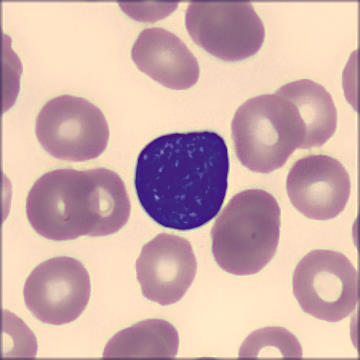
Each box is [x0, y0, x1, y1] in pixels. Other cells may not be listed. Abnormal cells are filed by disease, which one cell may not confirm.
Microscope photo of a blood film.
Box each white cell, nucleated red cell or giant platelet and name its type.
Undifferentiated blast: [132, 128, 230, 231]